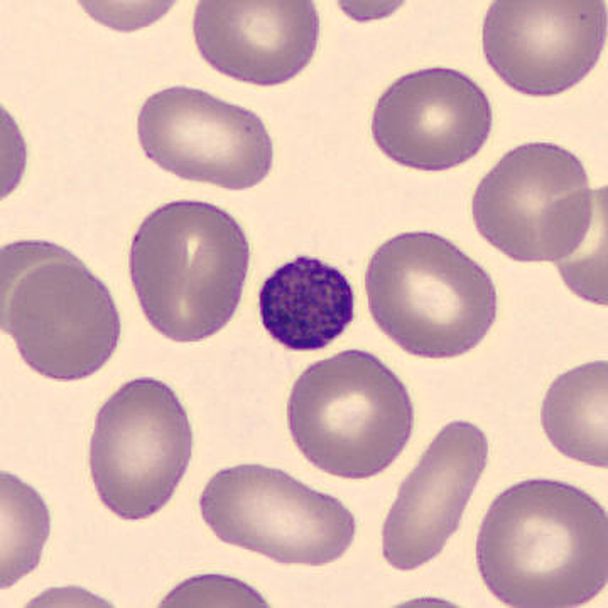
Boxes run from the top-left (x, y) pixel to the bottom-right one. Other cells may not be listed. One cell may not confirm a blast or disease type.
Microscope photo of a blood film.
Giant platelet: (254, 254) to (357, 348)